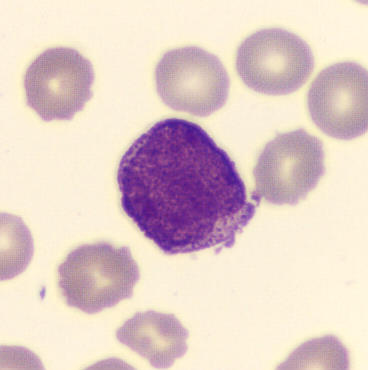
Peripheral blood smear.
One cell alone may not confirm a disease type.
Acute promyelocytic leukemia (AML-M3) cell.